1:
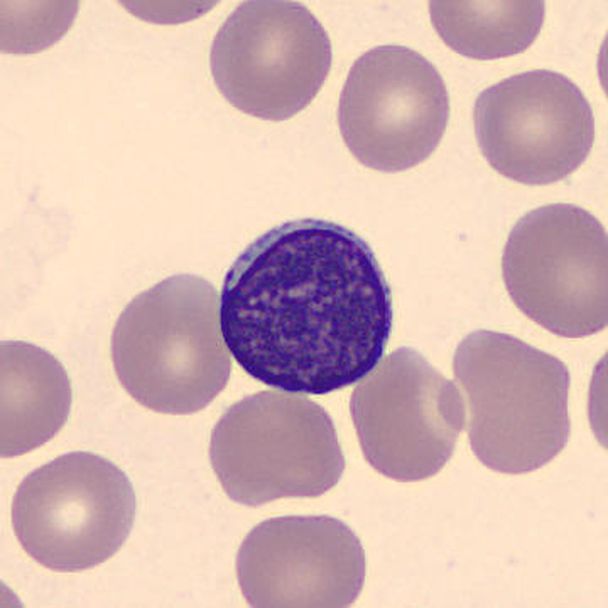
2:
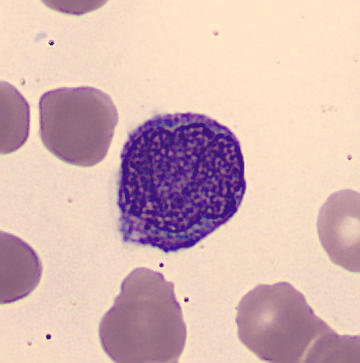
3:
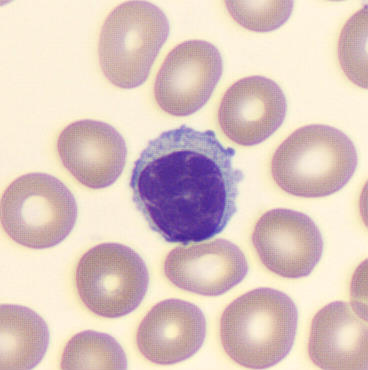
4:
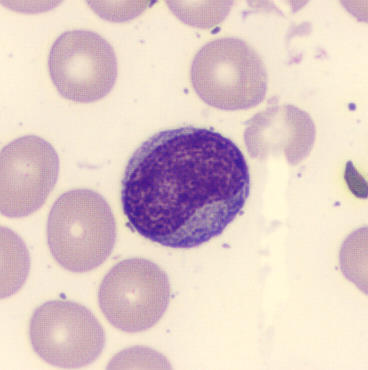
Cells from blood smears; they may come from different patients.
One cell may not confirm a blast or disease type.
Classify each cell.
1: lymphocyte
2: monoblast
3: chronic lymphocytic leukemia cell
4: lymphoblast